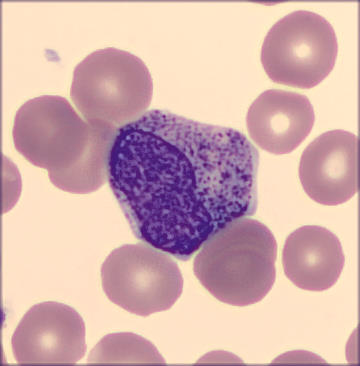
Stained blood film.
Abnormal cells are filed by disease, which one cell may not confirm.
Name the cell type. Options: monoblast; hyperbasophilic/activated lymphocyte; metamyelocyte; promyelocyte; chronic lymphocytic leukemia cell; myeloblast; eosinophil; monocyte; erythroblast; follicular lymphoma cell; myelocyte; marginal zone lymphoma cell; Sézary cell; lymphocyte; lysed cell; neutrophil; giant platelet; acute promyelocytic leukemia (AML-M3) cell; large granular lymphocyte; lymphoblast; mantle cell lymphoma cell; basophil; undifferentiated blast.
This is a metamyelocyte.